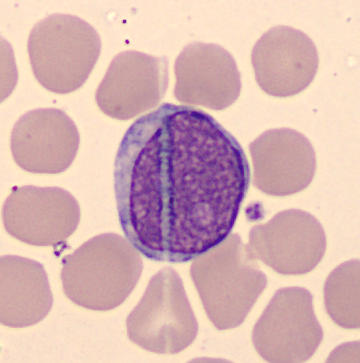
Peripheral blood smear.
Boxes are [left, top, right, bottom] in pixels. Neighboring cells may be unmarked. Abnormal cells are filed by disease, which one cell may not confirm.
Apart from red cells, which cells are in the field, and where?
Mantle cell lymphoma cell: [109, 103, 249, 263]